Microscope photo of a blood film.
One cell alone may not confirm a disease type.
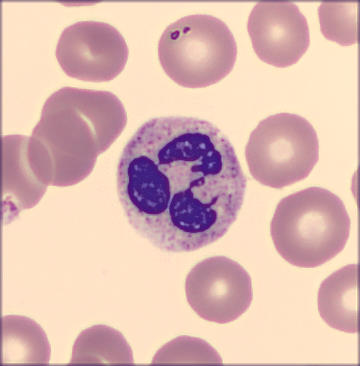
The cell is a neutrophil.